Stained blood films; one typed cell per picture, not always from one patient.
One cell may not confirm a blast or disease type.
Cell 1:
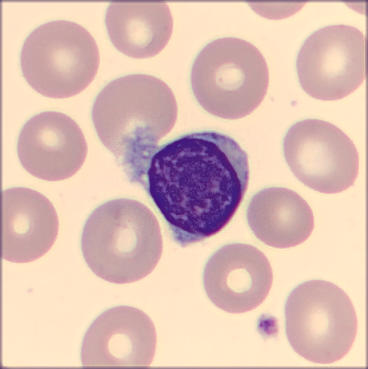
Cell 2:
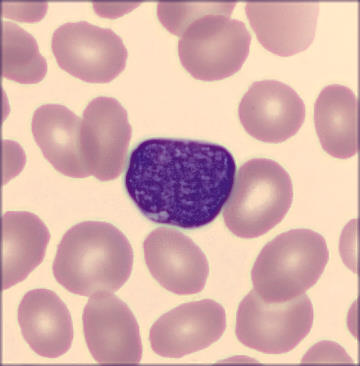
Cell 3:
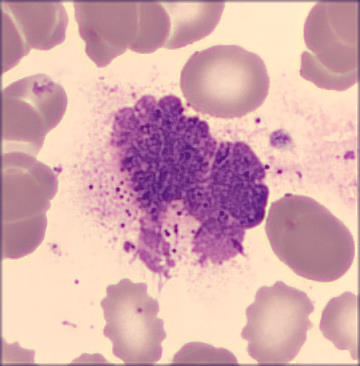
Cell 1: chronic lymphocytic leukemia cell
Cell 2: lymphoblast
Cell 3: lysed cell